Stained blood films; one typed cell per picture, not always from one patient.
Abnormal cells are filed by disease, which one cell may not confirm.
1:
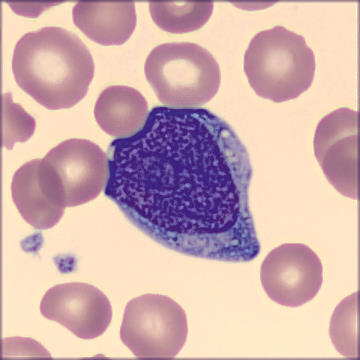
Lymphoblast.
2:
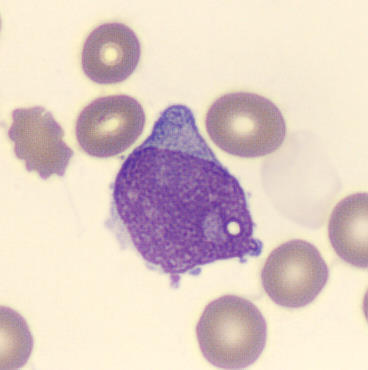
Undifferentiated blast.